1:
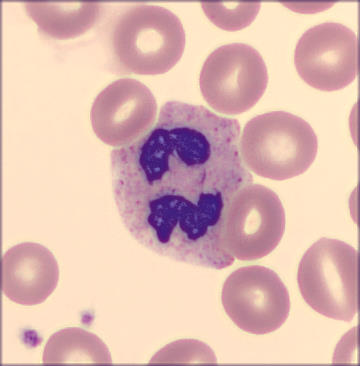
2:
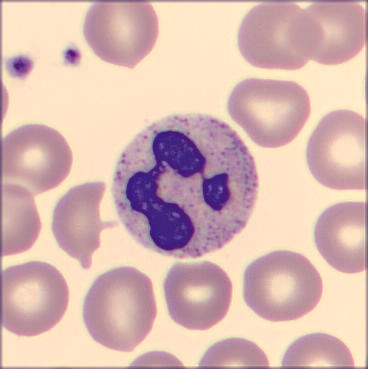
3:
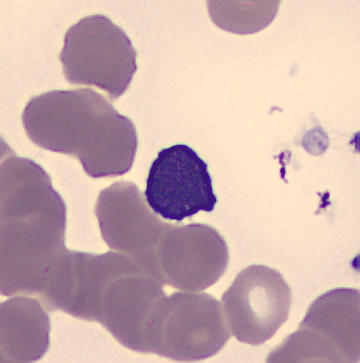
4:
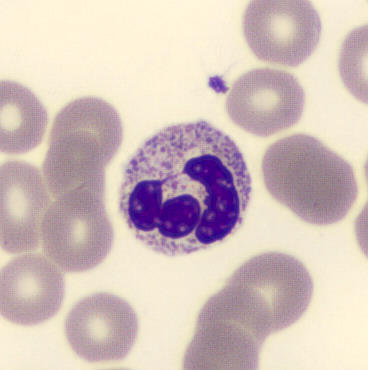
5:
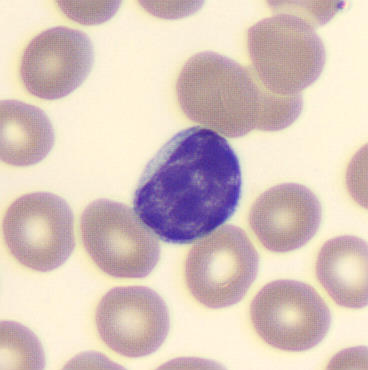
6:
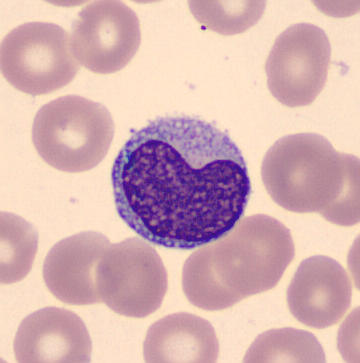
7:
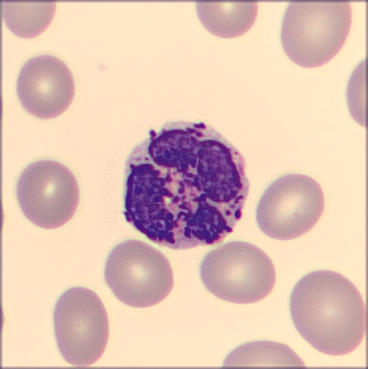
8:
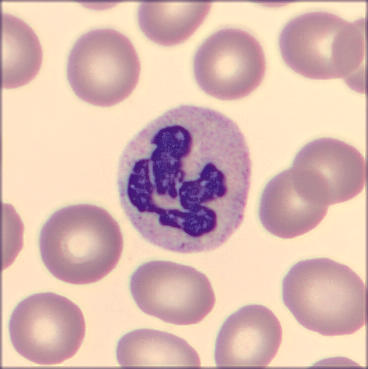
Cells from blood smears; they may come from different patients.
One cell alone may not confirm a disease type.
1: neutrophil
2: neutrophil
3: Sézary cell
4: neutrophil
5: chronic lymphocytic leukemia cell
6: hyperbasophilic/activated lymphocyte
7: basophil
8: large granular lymphocyte